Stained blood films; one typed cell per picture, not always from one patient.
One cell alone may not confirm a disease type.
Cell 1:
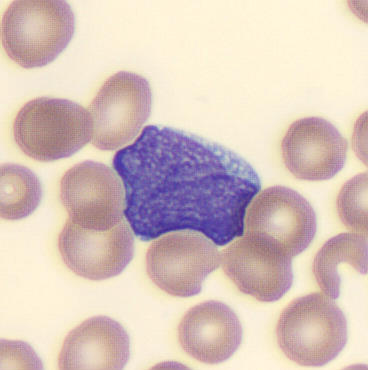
Lymphoblast.
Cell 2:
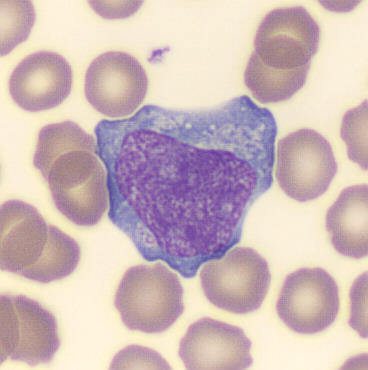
Hyperbasophilic/activated lymphocyte.